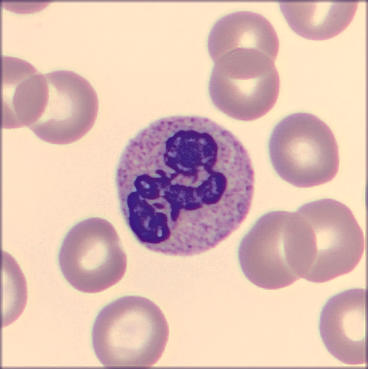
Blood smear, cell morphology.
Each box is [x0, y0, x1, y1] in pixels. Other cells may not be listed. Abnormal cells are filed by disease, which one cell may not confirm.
Neutrophil: [113, 114, 256, 260]